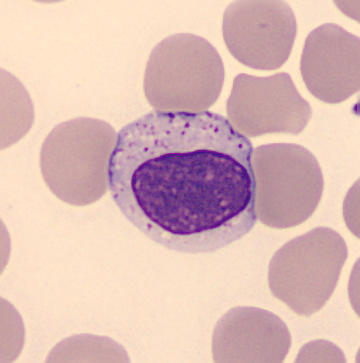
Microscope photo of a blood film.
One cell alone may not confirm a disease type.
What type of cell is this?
This is a large granular lymphocyte.